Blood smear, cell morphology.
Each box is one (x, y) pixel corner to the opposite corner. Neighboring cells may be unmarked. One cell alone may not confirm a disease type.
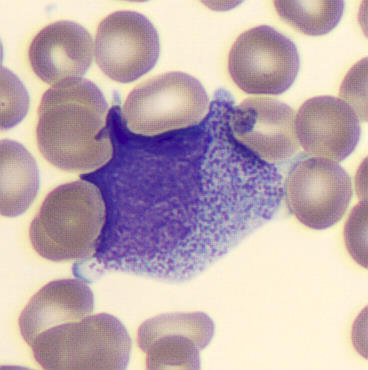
(82, 90) to (285, 288): promyelocyte